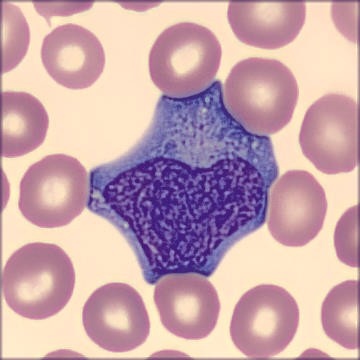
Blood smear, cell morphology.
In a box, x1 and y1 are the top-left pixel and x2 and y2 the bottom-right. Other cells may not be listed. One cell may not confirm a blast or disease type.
x1=86 y1=80 x2=278 y2=287: hyperbasophilic/activated lymphocyte